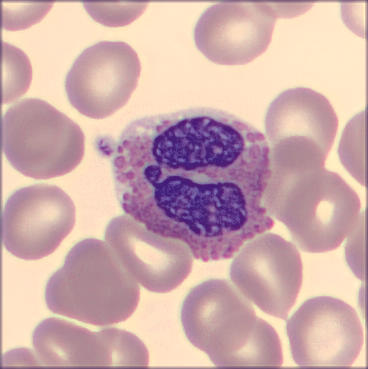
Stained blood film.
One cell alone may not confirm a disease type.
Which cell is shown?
The cell is an eosinophil.